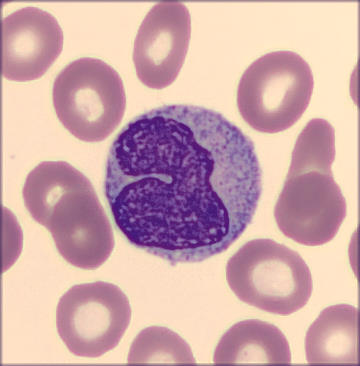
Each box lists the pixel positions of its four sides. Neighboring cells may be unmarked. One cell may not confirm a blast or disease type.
Stained blood film.
Monocyte: left=102, top=103, right=263, bottom=265